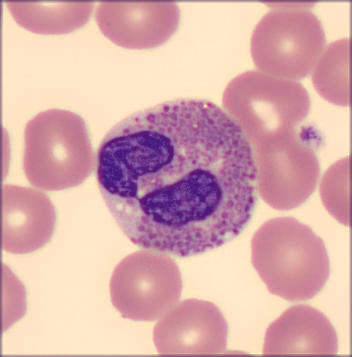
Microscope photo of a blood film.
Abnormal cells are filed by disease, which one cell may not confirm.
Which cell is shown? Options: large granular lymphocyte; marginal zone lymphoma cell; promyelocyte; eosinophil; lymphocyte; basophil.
The cell is an eosinophil.